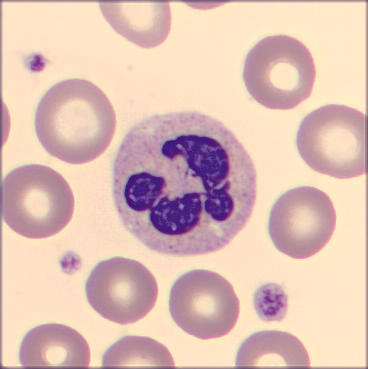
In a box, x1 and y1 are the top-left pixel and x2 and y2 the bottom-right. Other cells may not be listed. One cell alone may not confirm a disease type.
Microscope photo of a blood film.
x1=110 y1=107 x2=257 y2=256: neutrophil